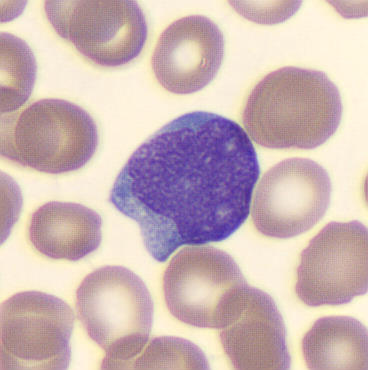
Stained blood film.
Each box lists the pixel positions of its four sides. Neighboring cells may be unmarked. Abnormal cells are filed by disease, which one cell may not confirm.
Undifferentiated blast: left=107, top=108, right=262, bottom=263